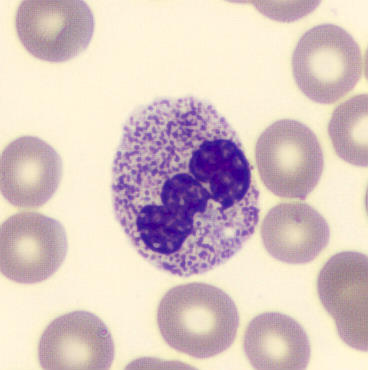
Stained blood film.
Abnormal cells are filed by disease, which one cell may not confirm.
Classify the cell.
Neutrophil.